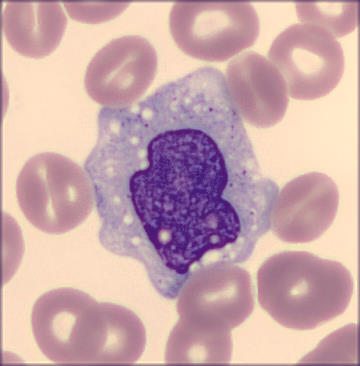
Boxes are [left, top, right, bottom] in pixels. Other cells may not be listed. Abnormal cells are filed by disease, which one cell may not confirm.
Peripheral blood smear.
Monocyte: [85, 61, 270, 302]